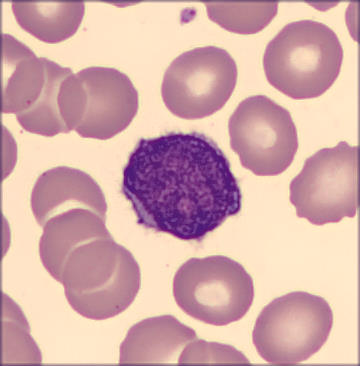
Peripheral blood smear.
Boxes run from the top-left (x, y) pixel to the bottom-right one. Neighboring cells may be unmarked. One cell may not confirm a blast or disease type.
(121, 130) to (242, 241): mantle cell lymphoma cell